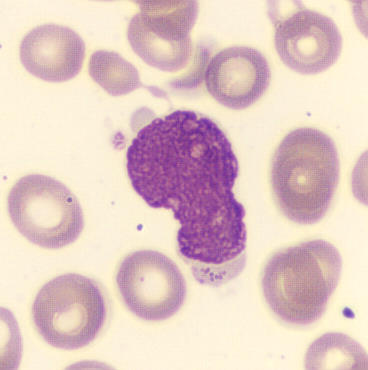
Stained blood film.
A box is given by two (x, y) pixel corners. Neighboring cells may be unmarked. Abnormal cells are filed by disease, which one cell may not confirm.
Lymphoblast: (126, 108)-(251, 288)